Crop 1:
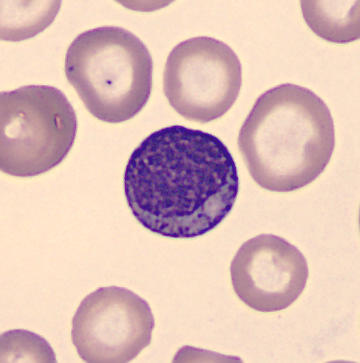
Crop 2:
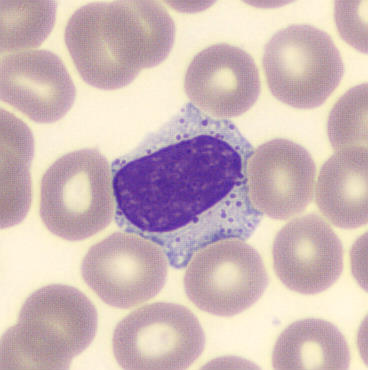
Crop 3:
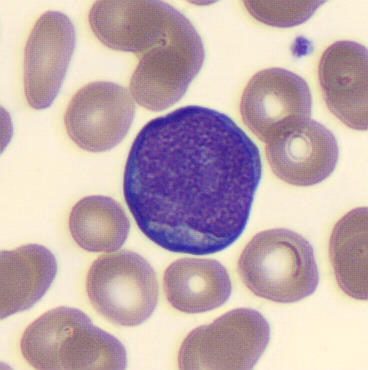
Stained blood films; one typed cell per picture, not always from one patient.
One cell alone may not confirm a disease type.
Crop 1: myelocyte
Crop 2: large granular lymphocyte
Crop 3: myeloblast